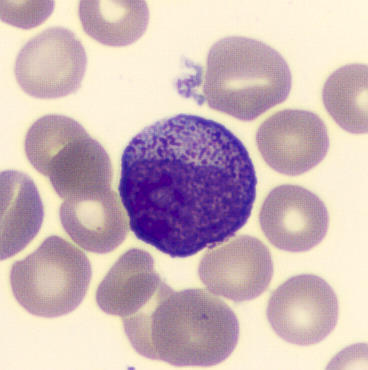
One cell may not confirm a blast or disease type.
Microscope photo of a blood film.
This is a promyelocyte.